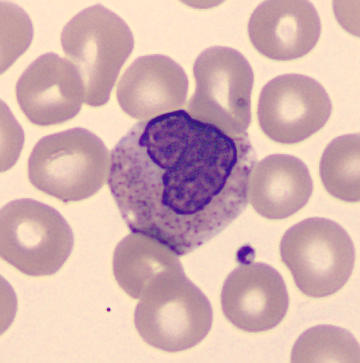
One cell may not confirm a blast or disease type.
Stained blood film.
Cell type: metamyelocyte.